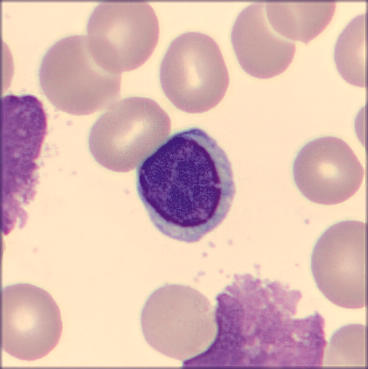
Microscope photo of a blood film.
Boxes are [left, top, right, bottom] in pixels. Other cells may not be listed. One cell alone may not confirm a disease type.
Chronic lymphocytic leukemia cell: [136, 125, 236, 243]